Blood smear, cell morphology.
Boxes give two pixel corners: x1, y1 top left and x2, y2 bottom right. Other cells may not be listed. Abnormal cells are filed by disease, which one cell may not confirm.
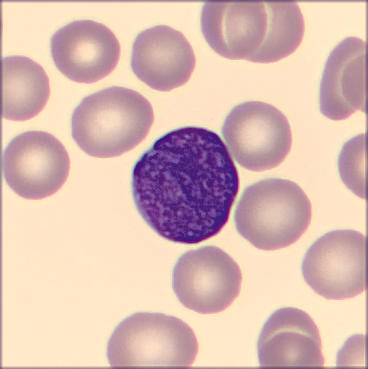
Lymphoblast: x1=129 y1=123 x2=240 y2=245